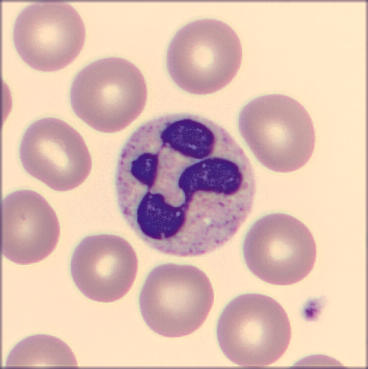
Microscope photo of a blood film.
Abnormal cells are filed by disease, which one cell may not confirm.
Neutrophil.